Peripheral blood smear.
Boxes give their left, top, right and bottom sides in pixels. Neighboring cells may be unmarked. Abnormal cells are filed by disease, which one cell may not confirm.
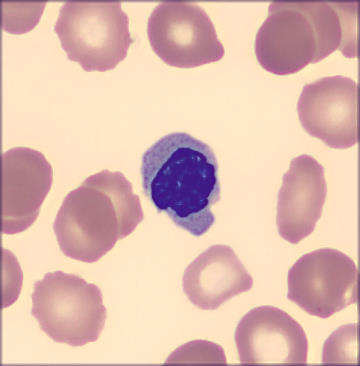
Erythroblast: left=140, top=131, right=220, bottom=236